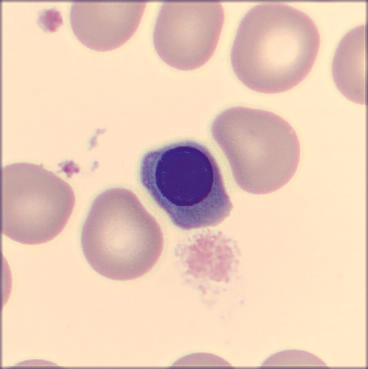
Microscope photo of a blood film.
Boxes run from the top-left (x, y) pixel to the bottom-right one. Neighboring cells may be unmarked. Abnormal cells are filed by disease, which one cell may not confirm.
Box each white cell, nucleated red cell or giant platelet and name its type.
Erythroblast: (138, 138) to (229, 228)